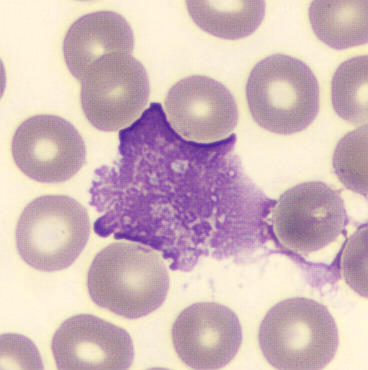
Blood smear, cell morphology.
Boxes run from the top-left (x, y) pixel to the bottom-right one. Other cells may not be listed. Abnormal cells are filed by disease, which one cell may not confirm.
(88, 102) to (270, 273): lysed cell